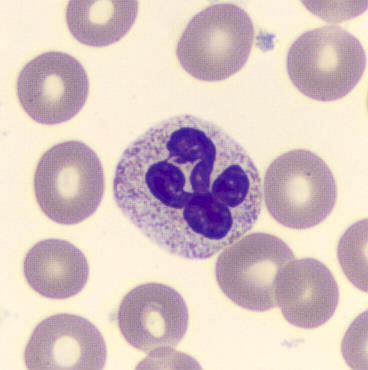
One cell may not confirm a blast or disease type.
Stained blood film.
Neutrophil.